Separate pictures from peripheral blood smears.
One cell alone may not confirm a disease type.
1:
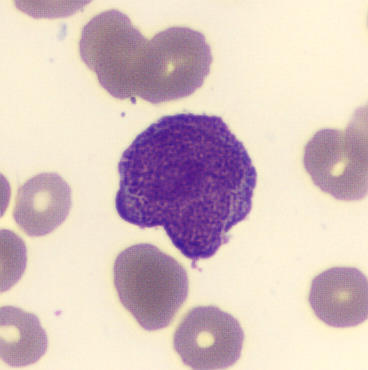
Acute promyelocytic leukemia (AML-M3) cell.
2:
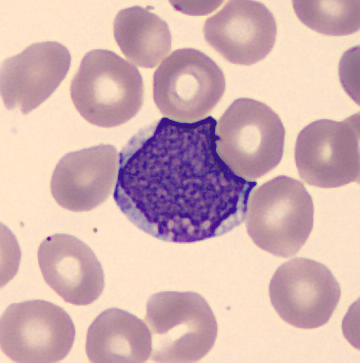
Undifferentiated blast.
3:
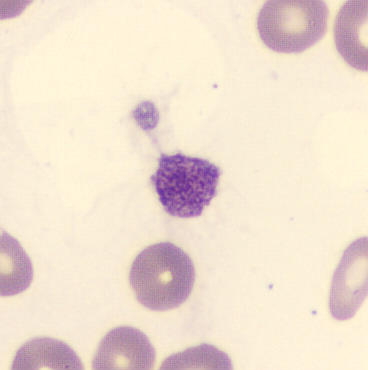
Giant platelet.